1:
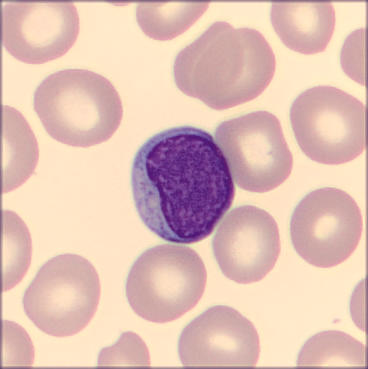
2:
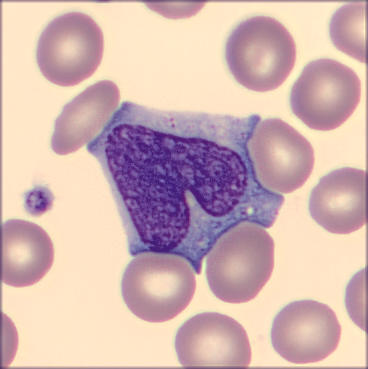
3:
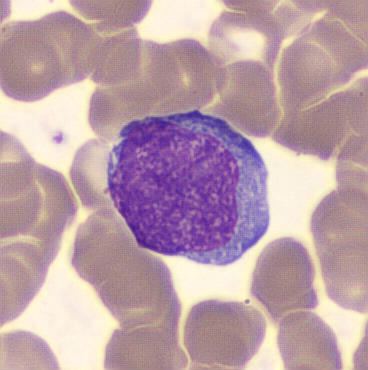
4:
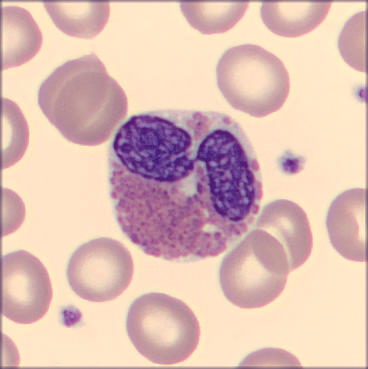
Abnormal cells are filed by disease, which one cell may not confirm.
Stained blood films; one typed cell per picture, not always from one patient.
1: lymphocyte
2: hyperbasophilic/activated lymphocyte
3: hyperbasophilic/activated lymphocyte
4: eosinophil